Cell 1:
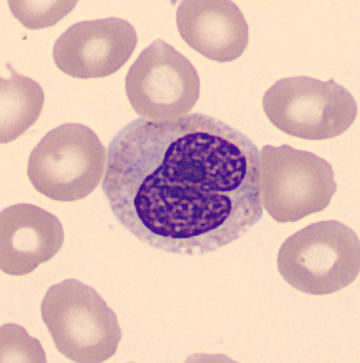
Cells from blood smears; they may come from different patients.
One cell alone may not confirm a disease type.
Metamyelocyte.
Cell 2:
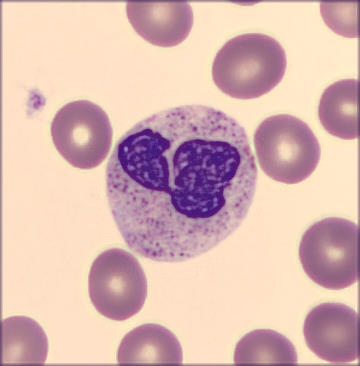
Neutrophil.
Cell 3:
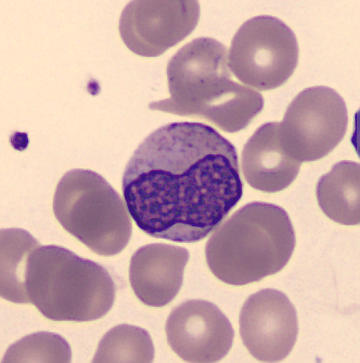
Metamyelocyte.